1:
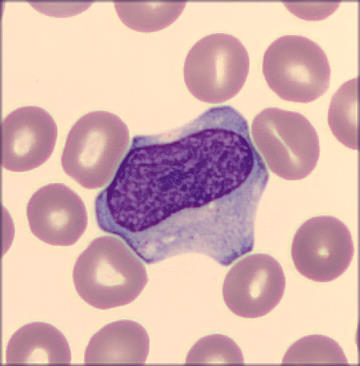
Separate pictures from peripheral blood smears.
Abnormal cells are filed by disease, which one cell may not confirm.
Hyperbasophilic/activated lymphocyte.
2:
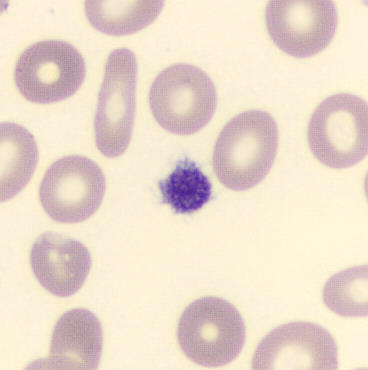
Giant platelet.